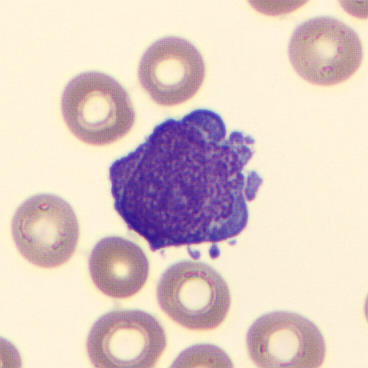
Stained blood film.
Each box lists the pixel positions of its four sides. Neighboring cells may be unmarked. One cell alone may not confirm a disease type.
Acute promyelocytic leukemia (AML-M3) cell: left=105, top=105, right=262, bottom=256